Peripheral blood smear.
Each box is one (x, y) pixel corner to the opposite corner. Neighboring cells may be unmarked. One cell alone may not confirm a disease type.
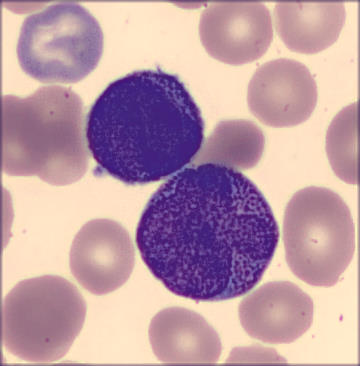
(85, 66) to (205, 185): acute promyelocytic leukemia (AML-M3) cell
(132, 162) to (280, 301): acute promyelocytic leukemia (AML-M3) cell